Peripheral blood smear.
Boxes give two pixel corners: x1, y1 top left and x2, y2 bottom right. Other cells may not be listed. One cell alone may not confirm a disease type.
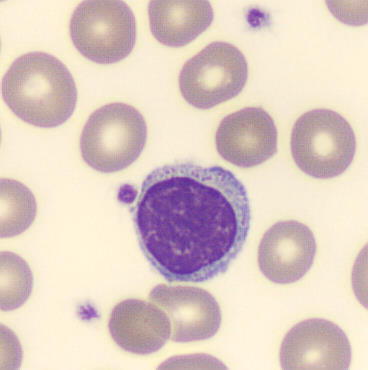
Large granular lymphocyte: x1=133 y1=158 x2=253 y2=285